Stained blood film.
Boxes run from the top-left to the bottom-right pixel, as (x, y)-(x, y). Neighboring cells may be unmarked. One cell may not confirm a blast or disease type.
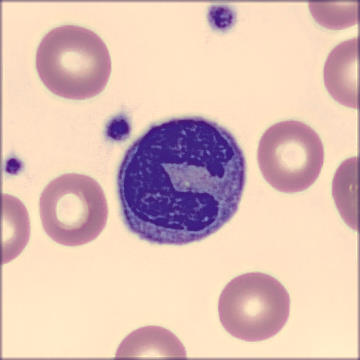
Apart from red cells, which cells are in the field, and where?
Monocyte: (114, 113)-(250, 249)